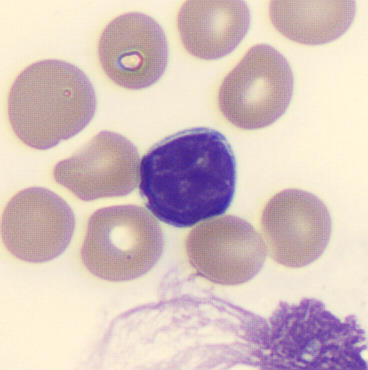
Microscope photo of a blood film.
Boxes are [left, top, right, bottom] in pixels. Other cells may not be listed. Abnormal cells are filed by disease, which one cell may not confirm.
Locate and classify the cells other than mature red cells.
Chronic lymphocytic leukemia cell: [137, 122, 240, 229]
Chronic lymphocytic leukemia cell: [237, 295, 368, 368]